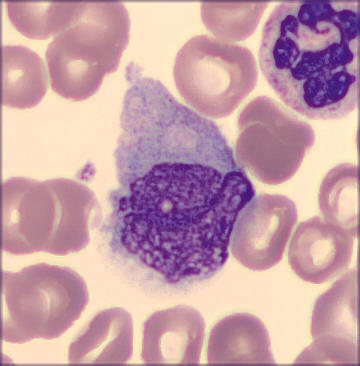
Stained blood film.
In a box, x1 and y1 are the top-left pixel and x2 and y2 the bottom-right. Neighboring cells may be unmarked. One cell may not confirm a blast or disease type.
Monocyte: x1=104 y1=87 x2=253 y2=301
Neutrophil: x1=257 y1=0 x2=359 y2=122